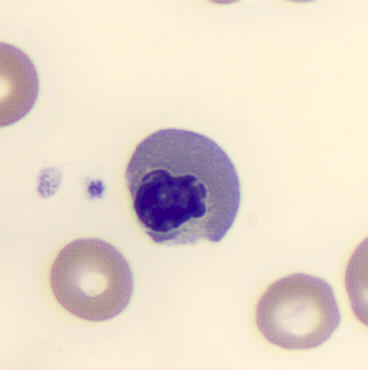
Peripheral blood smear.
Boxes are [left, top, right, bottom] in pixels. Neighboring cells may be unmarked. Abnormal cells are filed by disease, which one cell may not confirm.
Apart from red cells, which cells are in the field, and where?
Erythroblast: [126, 126, 242, 248]